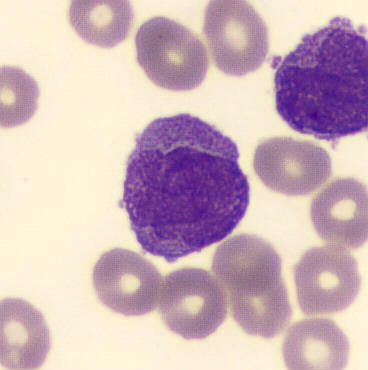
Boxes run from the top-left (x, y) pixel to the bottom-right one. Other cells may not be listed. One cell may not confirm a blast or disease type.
Microscope photo of a blood film.
Acute promyelocytic leukemia (AML-M3) cell: (119, 112) to (252, 262)
Acute promyelocytic leukemia (AML-M3) cell: (255, 24) to (368, 140)